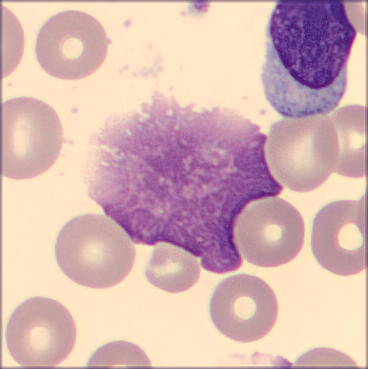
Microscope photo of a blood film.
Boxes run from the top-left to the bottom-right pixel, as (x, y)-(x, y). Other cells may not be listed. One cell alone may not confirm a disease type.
Lysed cell: (82, 94)-(281, 278)
Marginal zone lymphoma cell: (260, 3)-(345, 119)